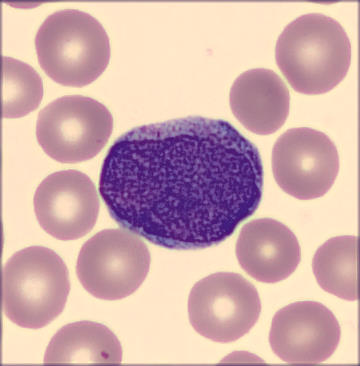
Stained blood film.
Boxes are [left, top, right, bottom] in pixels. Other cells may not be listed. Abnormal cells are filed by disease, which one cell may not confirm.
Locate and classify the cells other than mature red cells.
Acute promyelocytic leukemia (AML-M3) cell: [98, 114, 264, 253]